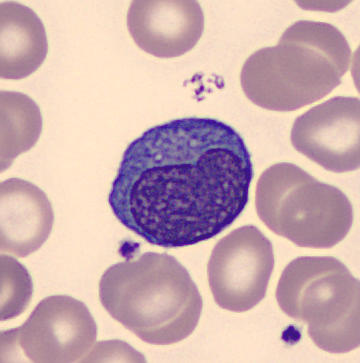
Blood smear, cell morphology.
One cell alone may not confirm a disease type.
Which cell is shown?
The cell is a hyperbasophilic/activated lymphocyte.